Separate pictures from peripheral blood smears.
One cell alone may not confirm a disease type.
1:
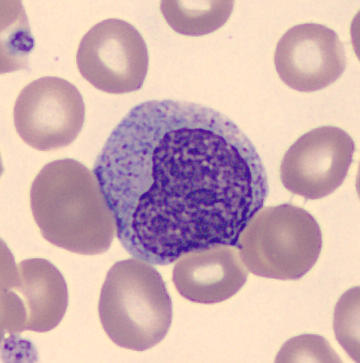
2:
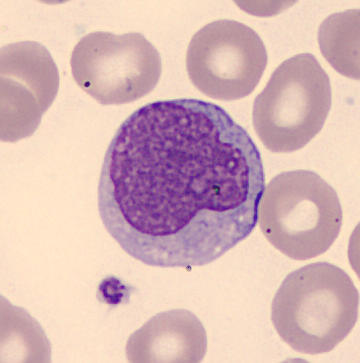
1: promyelocyte
2: mantle cell lymphoma cell